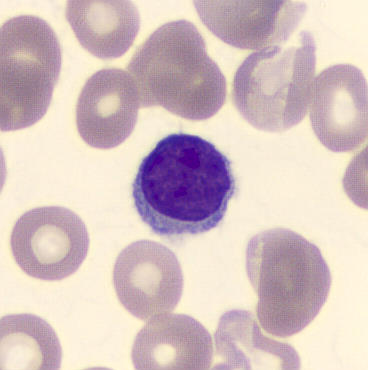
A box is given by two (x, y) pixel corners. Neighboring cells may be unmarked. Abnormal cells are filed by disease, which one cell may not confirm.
Stained blood film.
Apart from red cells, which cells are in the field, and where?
Lymphocyte: (129, 130)-(239, 240)